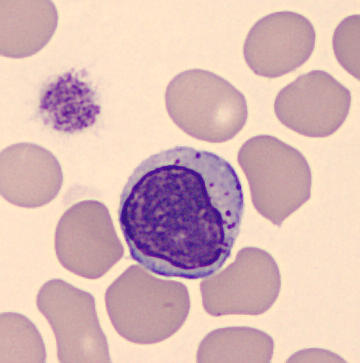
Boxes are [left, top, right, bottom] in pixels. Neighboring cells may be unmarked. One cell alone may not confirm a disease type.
Stained blood film.
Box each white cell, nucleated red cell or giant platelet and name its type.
Large granular lymphocyte: [117, 142, 245, 281]